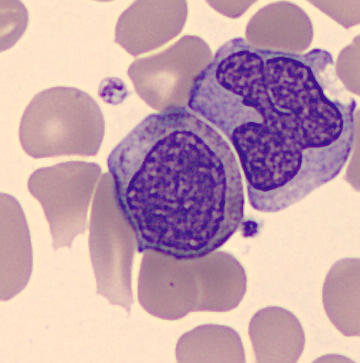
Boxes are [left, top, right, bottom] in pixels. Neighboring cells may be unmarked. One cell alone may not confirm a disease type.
Peripheral blood smear.
Myelocyte: [106, 105, 245, 261]
Monocyte: [198, 38, 350, 196]